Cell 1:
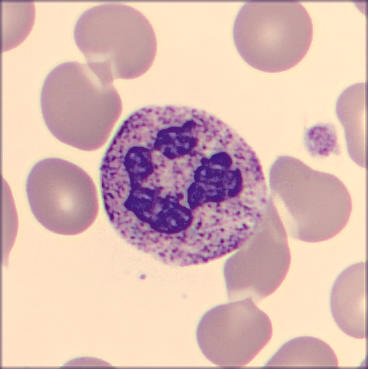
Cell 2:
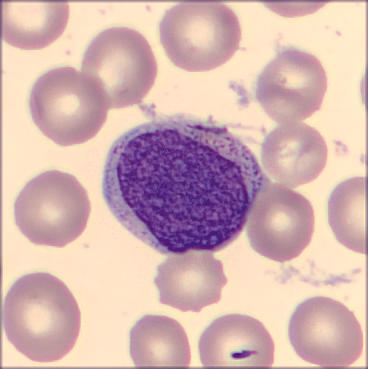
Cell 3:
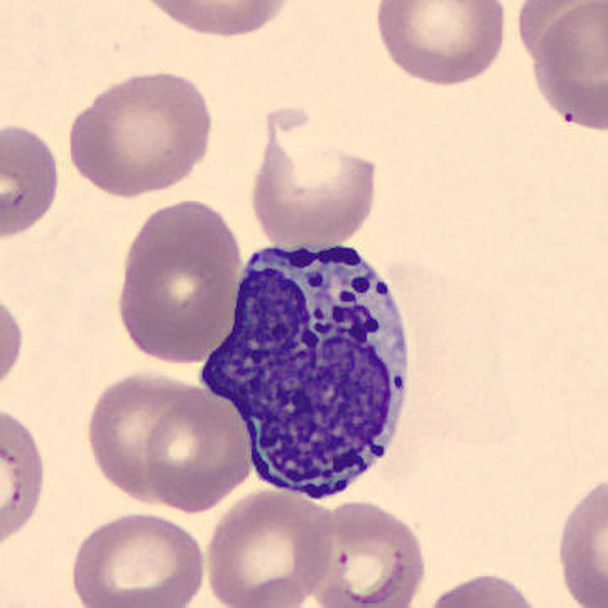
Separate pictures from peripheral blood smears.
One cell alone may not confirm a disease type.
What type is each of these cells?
Cell 1: neutrophil
Cell 2: myeloblast
Cell 3: basophil